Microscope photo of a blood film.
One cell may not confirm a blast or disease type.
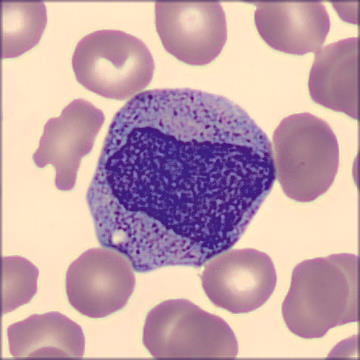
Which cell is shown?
The cell is an acute promyelocytic leukemia (AML-M3) cell.